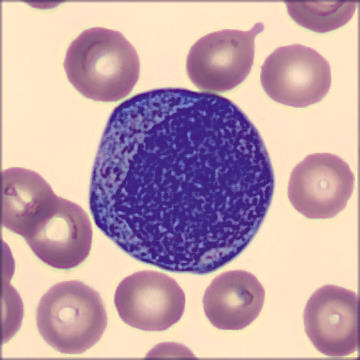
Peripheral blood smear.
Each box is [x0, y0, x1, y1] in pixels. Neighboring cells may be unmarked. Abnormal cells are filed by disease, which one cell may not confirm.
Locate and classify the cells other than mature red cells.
Acute promyelocytic leukemia (AML-M3) cell: [88, 86, 272, 277]